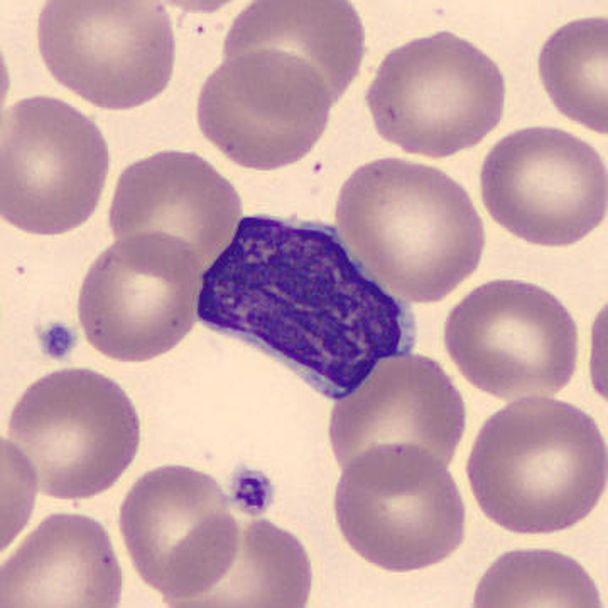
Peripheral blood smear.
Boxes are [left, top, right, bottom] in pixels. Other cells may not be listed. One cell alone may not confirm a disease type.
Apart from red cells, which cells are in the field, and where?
Chronic lymphocytic leukemia cell: [199, 211, 414, 401]